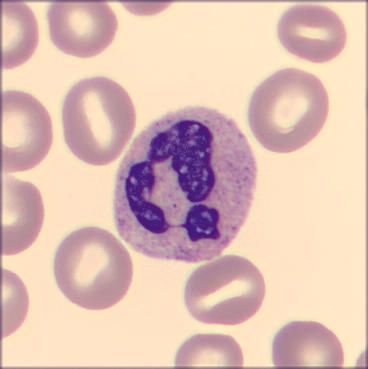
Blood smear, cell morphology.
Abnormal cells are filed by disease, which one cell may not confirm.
The cell is a neutrophil.